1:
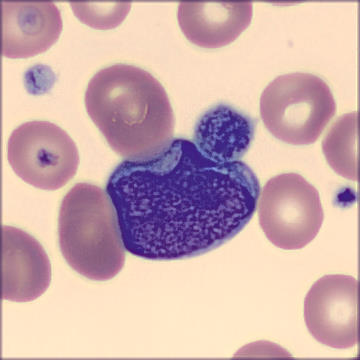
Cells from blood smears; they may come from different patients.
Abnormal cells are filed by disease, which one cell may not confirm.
Myeloblast.
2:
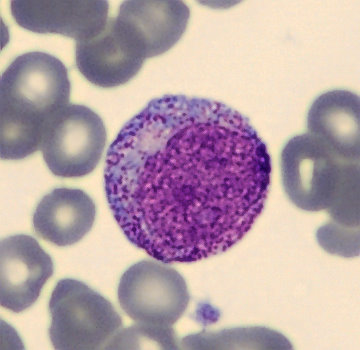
Promyelocyte.
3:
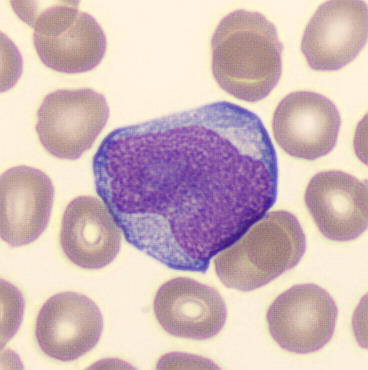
Monoblast.